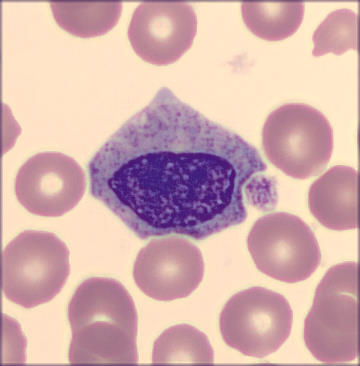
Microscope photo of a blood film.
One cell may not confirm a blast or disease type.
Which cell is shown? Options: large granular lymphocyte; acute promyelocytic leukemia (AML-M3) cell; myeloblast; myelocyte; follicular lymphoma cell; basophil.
This is a myelocyte.